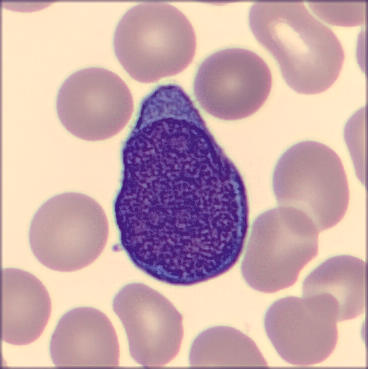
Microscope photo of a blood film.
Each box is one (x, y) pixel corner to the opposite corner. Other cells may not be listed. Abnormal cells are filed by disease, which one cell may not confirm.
(112, 81) to (248, 288): myeloblast